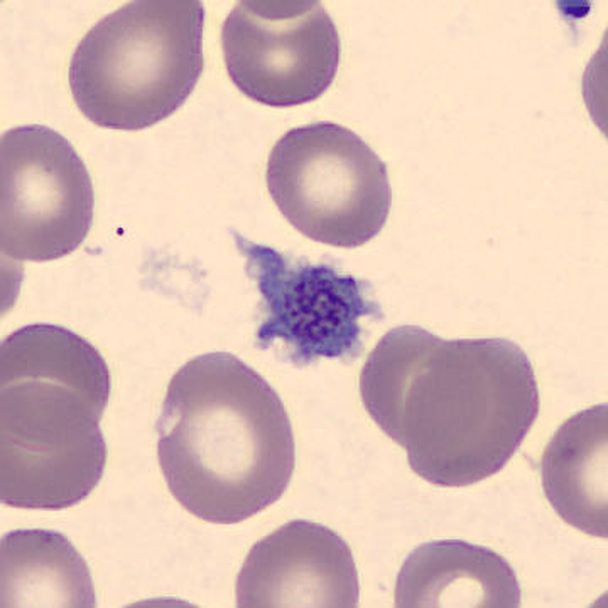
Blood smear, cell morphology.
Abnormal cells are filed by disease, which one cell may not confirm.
This is a giant platelet.